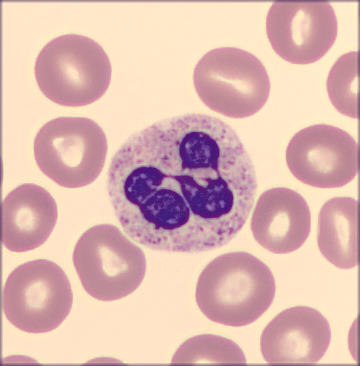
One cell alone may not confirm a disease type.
Blood smear, cell morphology.
Neutrophil.